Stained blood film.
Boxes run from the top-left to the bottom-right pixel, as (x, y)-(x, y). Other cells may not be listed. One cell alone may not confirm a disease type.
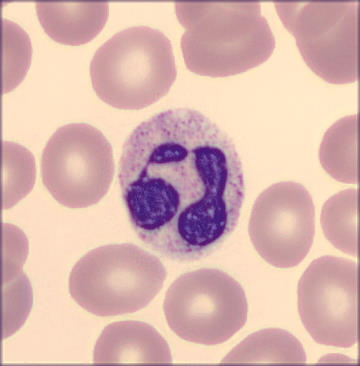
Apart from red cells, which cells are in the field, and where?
Neutrophil: (118, 107)-(246, 260)